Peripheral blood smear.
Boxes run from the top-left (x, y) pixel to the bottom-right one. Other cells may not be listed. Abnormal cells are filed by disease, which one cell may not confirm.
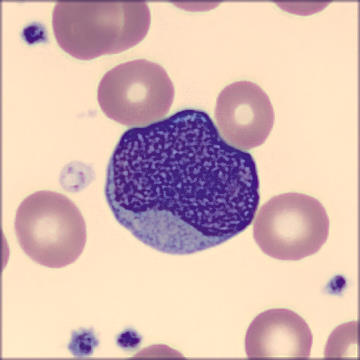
Myeloblast: (103, 107) to (261, 257)